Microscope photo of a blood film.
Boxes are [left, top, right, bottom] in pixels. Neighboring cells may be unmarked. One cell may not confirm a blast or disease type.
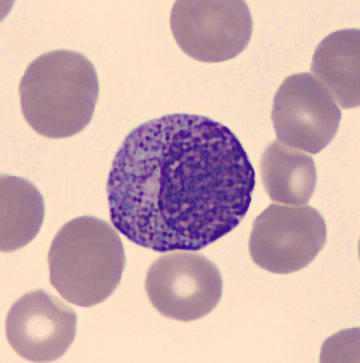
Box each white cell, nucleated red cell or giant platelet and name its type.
Promyelocyte: [122, 97, 275, 242]